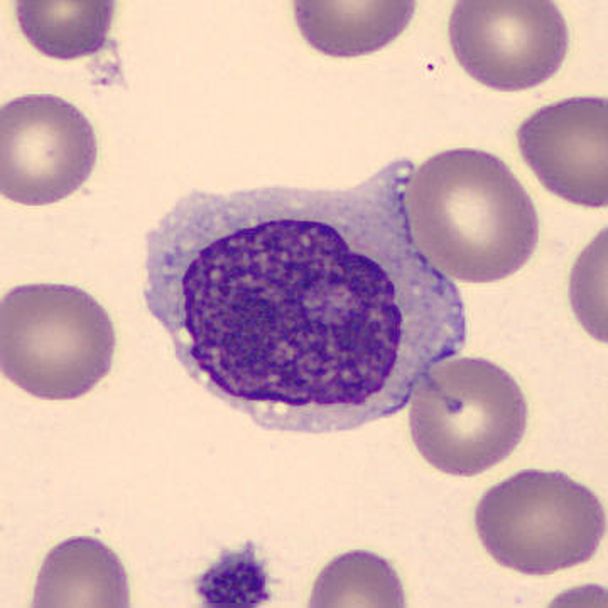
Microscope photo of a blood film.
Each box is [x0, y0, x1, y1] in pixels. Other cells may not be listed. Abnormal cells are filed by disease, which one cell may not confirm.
[143, 175, 457, 433]: marginal zone lymphoma cell